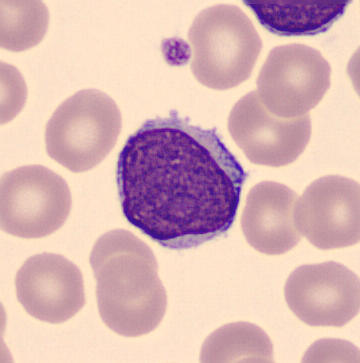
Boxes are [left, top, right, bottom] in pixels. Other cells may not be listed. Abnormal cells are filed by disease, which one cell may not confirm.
Blood smear, cell morphology.
Marginal zone lymphoma cell: [114, 107, 244, 252]